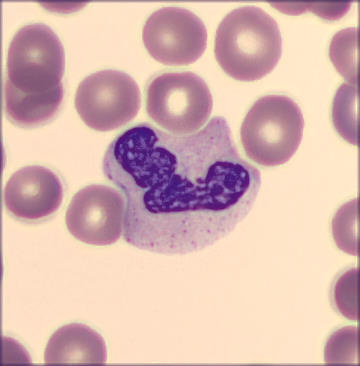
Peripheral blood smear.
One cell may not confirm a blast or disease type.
Classified as a neutrophil.